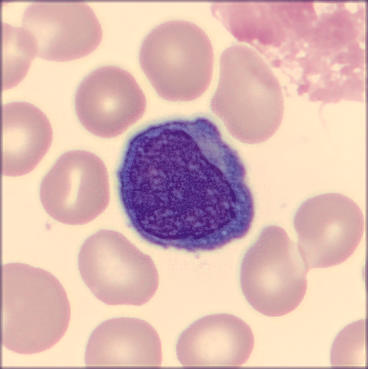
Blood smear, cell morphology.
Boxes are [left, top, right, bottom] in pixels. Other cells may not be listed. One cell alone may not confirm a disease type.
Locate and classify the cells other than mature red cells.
Hyperbasophilic/activated lymphocyte: [113, 114, 256, 256]